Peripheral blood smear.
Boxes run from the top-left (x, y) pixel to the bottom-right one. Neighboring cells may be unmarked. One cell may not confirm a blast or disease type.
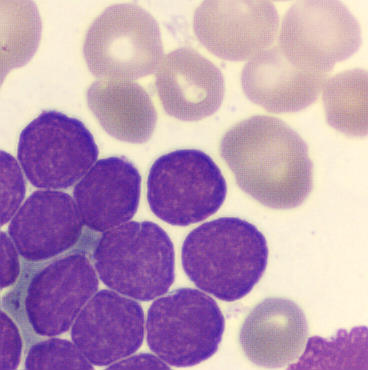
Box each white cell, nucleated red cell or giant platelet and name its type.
8 cells are marked: follicular lymphoma cell (8).
Follicular lymphoma cell: (9, 178) to (106, 248)
Follicular lymphoma cell: (11, 93) to (93, 185)
Follicular lymphoma cell: (30, 260) to (74, 318)
Follicular lymphoma cell: (69, 299) to (132, 359)
Follicular lymphoma cell: (93, 217) to (175, 287)
Follicular lymphoma cell: (125, 274) to (232, 366)
Follicular lymphoma cell: (147, 134) to (222, 224)
Follicular lymphoma cell: (185, 206) to (267, 291)